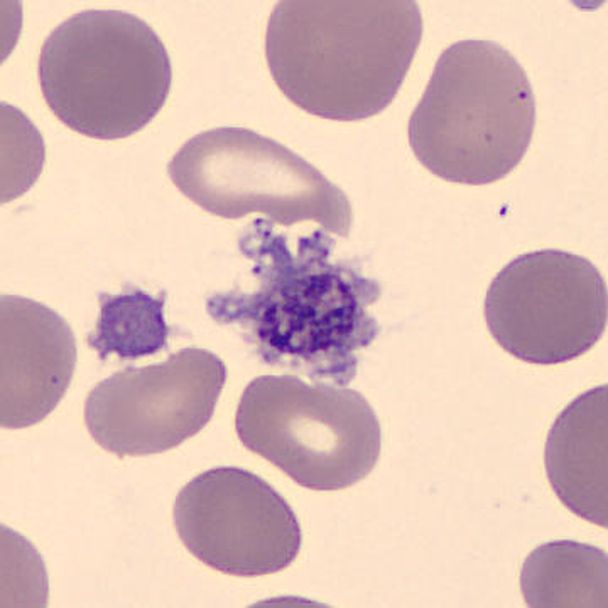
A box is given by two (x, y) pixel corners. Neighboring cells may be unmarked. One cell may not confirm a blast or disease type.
Blood smear, cell morphology.
Giant platelet: (87, 289)-(172, 367)